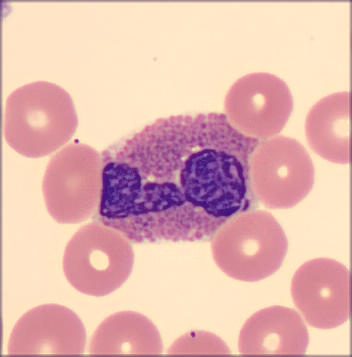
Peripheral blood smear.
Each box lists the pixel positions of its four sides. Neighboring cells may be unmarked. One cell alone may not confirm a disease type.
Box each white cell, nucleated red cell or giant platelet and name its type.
Eosinophil: left=97, top=109, right=259, bottom=245